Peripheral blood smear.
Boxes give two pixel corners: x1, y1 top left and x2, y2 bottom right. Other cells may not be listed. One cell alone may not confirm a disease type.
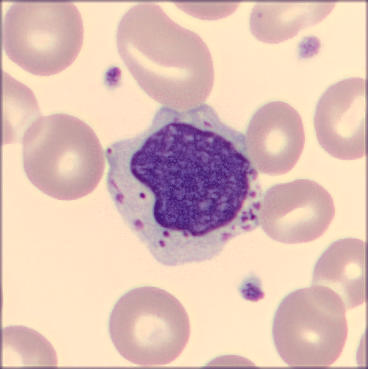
x1=104 y1=103 x2=258 y2=267: large granular lymphocyte